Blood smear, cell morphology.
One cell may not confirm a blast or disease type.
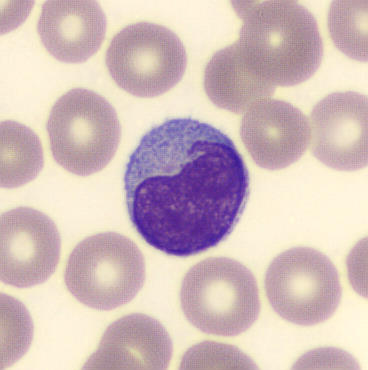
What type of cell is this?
This is a hyperbasophilic/activated lymphocyte.